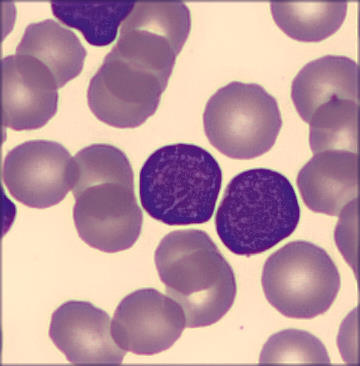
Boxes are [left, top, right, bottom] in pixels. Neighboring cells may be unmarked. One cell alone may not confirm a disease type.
Blood smear, cell morphology.
Follicular lymphoma cell: [137, 140, 221, 226]
Follicular lymphoma cell: [206, 160, 294, 250]